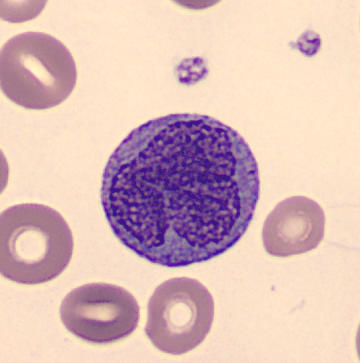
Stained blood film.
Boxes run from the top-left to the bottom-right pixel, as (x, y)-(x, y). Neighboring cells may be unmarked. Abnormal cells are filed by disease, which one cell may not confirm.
(98, 111)-(261, 268): monoblast